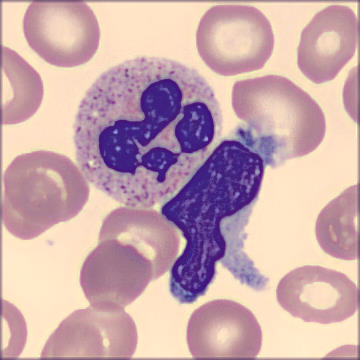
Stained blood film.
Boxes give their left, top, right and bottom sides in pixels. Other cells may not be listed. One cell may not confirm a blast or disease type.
Large granular lymphocyte: left=161, top=120, right=278, bottom=303